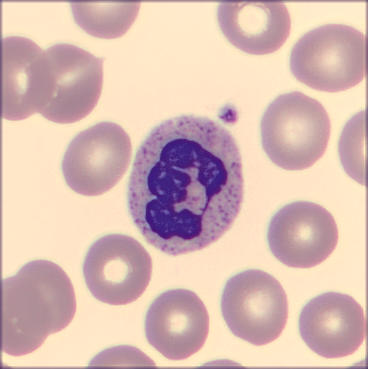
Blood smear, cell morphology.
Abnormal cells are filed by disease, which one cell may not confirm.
Classified as a neutrophil.